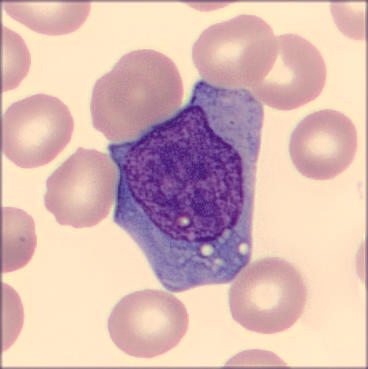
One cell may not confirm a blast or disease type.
Blood smear, cell morphology.
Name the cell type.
Hyperbasophilic/activated lymphocyte.